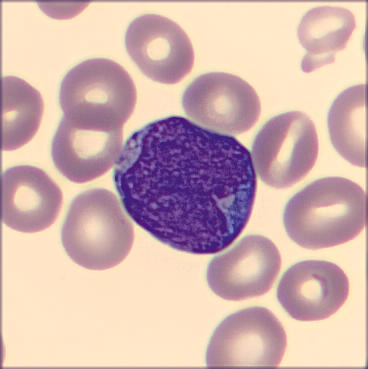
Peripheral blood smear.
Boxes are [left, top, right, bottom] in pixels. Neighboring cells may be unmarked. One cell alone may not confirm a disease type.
[112, 114, 258, 257]: lymphoblast